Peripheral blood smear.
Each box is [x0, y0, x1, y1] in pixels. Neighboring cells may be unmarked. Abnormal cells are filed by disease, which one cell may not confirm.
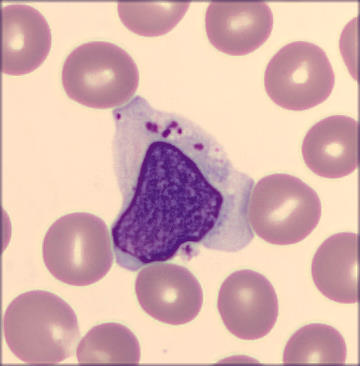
[108, 99, 252, 275]: large granular lymphocyte